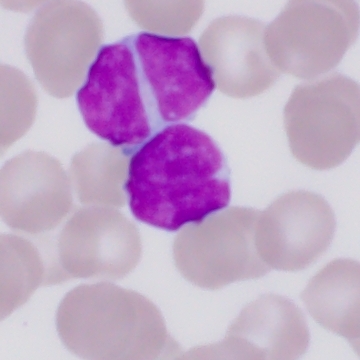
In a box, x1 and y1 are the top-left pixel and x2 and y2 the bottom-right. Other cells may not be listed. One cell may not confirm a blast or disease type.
Blood smear, cell morphology.
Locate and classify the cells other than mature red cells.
Follicular lymphoma cell: x1=78 y1=24 x2=215 y2=133
Follicular lymphoma cell: x1=125 y1=131 x2=234 y2=245